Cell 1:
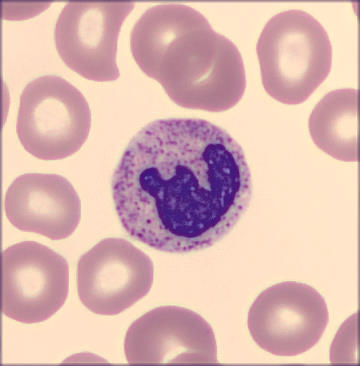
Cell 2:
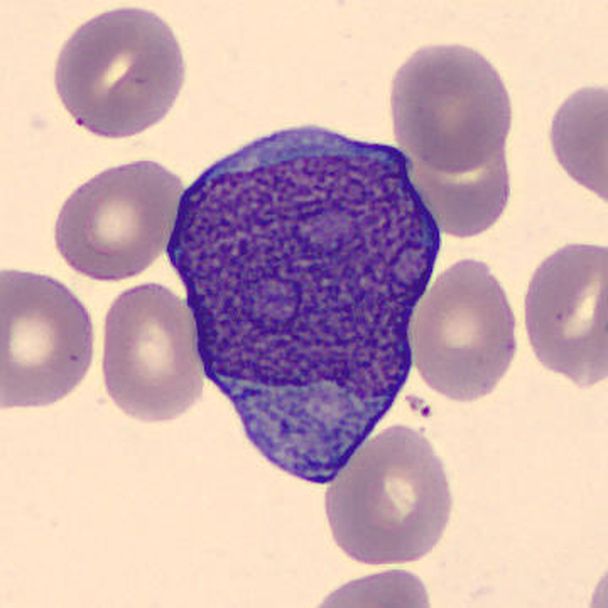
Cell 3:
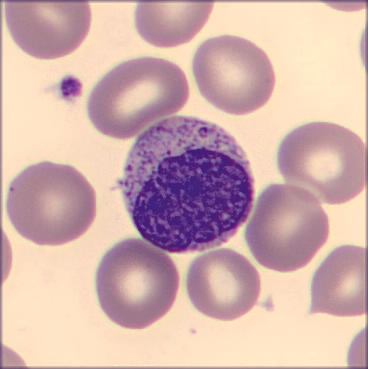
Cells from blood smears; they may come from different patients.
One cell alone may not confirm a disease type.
Cell 1: neutrophil
Cell 2: myeloblast
Cell 3: myelocyte